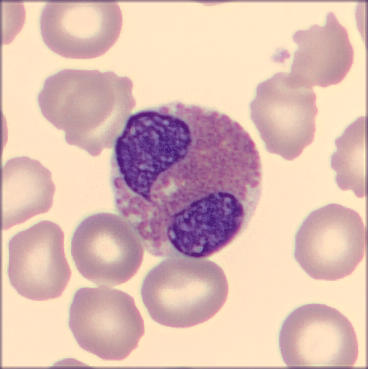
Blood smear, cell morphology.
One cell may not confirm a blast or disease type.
Cell type: eosinophil.